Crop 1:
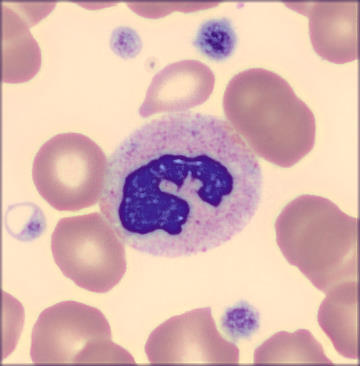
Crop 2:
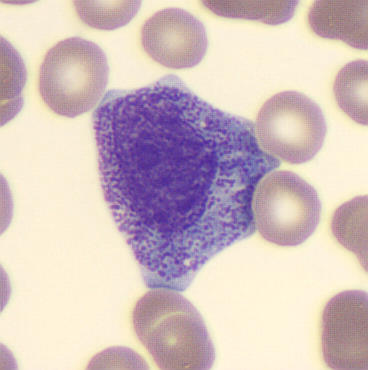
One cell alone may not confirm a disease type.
Stained blood films; one typed cell per picture, not always from one patient.
Crop 1: neutrophil
Crop 2: promyelocyte